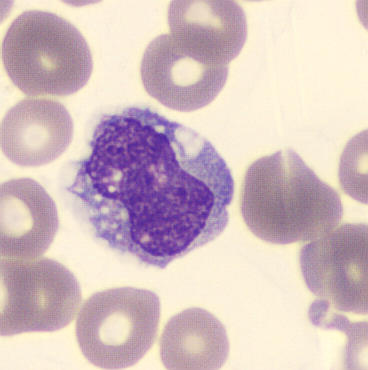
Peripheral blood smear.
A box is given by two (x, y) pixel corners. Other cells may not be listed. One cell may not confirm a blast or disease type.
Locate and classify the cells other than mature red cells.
Monocyte: (59, 103)-(237, 271)